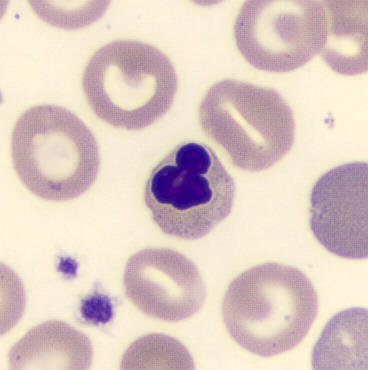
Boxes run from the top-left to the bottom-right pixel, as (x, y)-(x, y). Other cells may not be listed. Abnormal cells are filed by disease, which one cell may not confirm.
Stained blood film.
Erythroblast: (144, 139)-(235, 240)